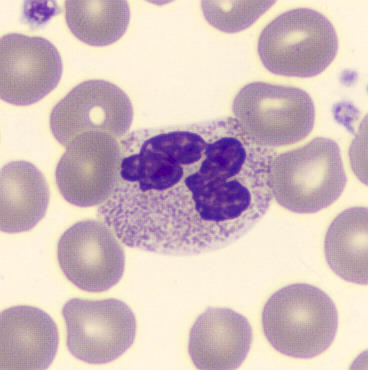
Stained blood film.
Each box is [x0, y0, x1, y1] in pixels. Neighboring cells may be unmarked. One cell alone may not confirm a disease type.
Neutrophil: [97, 116, 277, 260]